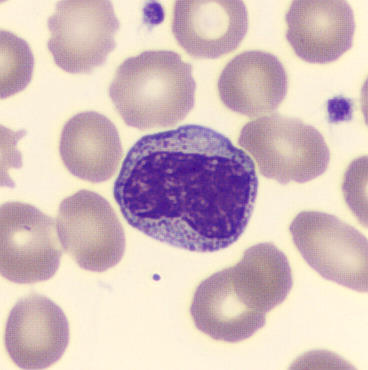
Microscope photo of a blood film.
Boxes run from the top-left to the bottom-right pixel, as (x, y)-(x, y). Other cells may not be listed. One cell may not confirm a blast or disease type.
(112, 121)-(260, 256): metamyelocyte